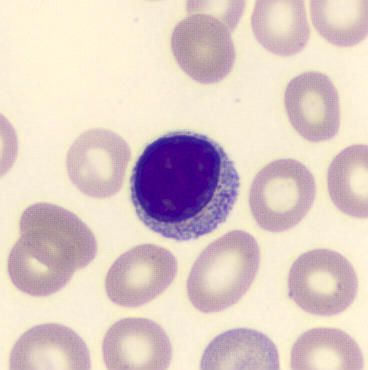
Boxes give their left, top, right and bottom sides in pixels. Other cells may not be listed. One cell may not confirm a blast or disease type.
Microscope photo of a blood film.
left=129, top=126, right=242, bottom=242: lymphocyte